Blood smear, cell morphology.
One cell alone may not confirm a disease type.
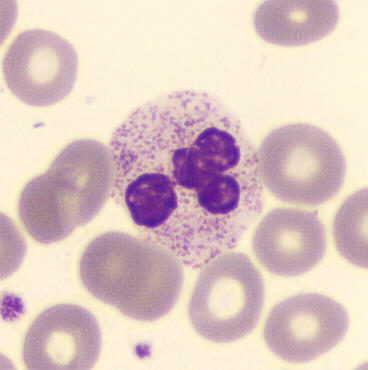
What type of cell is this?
The cell is a neutrophil.